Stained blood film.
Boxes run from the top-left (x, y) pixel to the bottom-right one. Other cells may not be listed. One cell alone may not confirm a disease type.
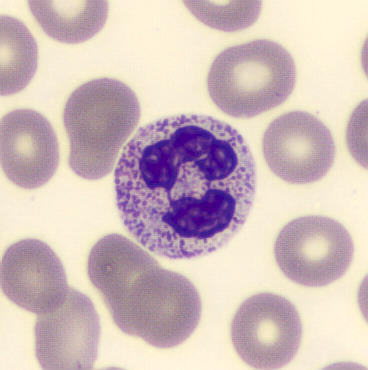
(113, 108) to (259, 259): neutrophil